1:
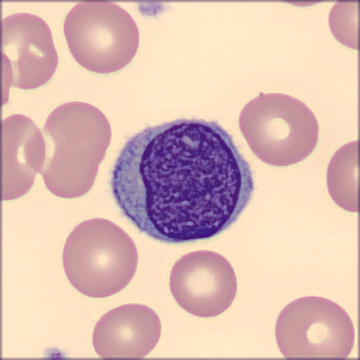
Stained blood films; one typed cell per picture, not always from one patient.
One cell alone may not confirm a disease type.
Mantle cell lymphoma cell.
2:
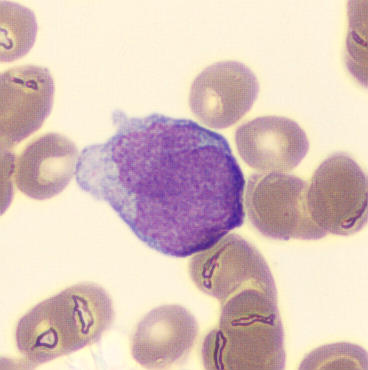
Acute promyelocytic leukemia (AML-M3) cell.
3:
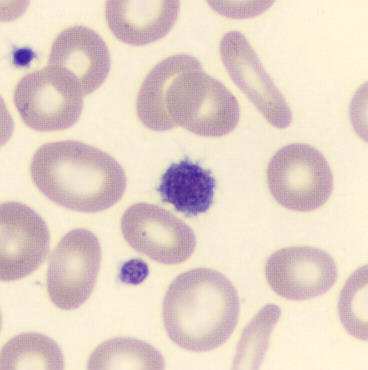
Giant platelet.